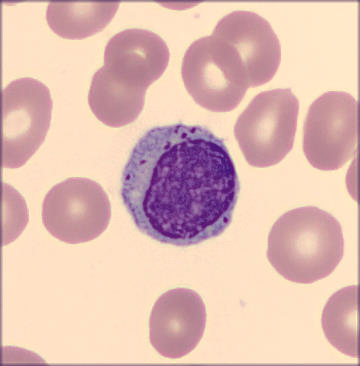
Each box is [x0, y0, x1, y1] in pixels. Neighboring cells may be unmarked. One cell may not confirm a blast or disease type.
Stained blood film.
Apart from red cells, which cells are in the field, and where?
Large granular lymphocyte: [119, 121, 240, 247]